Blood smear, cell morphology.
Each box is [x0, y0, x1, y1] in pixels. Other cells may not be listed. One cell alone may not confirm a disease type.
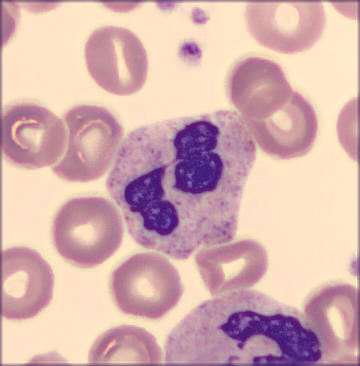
Neutrophil: [106, 111, 256, 261]
Neutrophil: [160, 288, 326, 365]